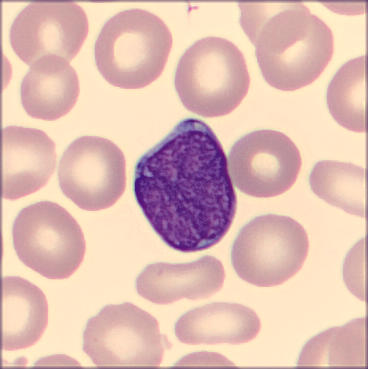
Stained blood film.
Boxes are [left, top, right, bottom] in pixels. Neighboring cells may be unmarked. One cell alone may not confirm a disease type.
[130, 116, 239, 255]: Sézary cell